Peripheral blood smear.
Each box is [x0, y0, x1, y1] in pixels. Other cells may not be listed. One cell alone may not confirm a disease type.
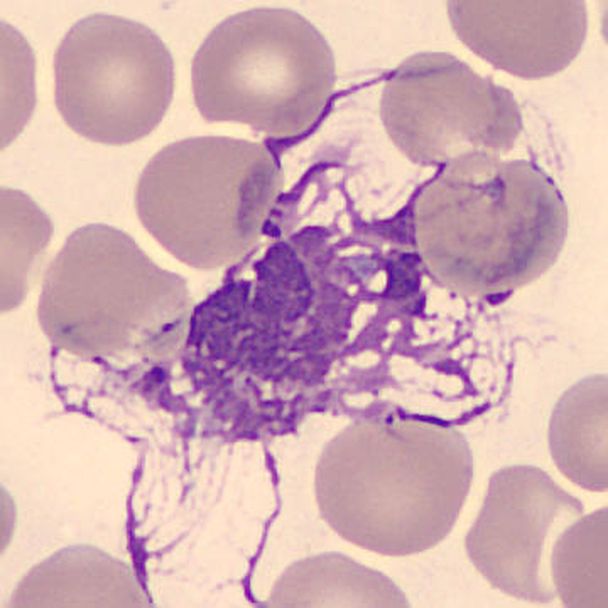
Lysed cell: [196, 60, 563, 434]